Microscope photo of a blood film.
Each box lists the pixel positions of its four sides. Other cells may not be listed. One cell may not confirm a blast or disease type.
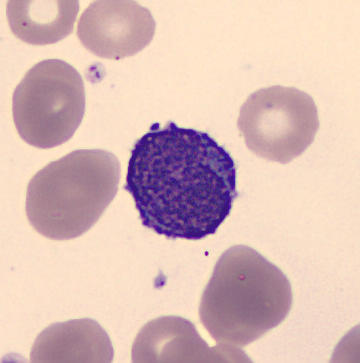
Acute promyelocytic leukemia (AML-M3) cell: left=125, top=121, right=238, bottom=241